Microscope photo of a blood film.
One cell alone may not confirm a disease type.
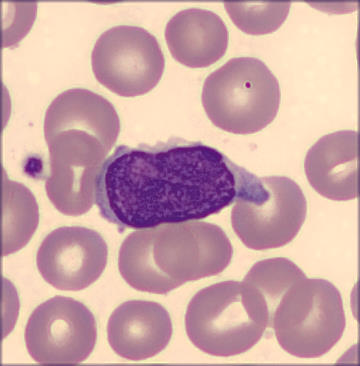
Sézary cell.